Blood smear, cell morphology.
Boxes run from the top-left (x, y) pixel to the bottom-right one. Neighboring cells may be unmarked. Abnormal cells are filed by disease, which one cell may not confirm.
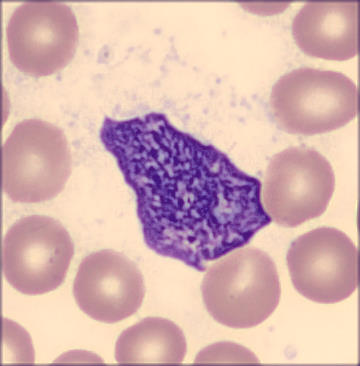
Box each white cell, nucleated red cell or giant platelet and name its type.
Lysed cell: (97, 107) to (270, 272)